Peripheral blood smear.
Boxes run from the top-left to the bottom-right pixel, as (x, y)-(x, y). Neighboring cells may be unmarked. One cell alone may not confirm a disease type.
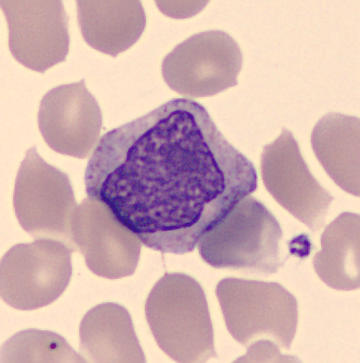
Myelocyte: (83, 97)-(256, 255)